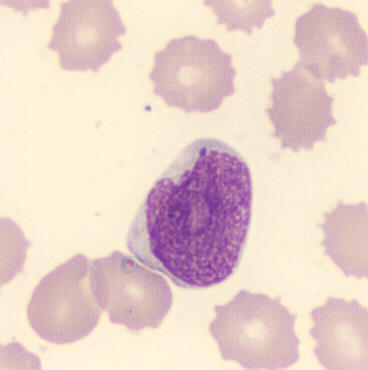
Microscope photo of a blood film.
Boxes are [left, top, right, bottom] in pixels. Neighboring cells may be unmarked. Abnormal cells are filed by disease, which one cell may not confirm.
Undifferentiated blast: [131, 136, 256, 291]